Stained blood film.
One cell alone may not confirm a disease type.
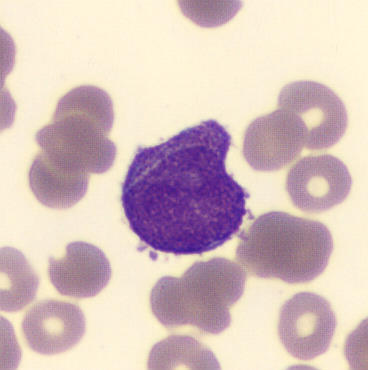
Acute promyelocytic leukemia (AML-M3) cell.